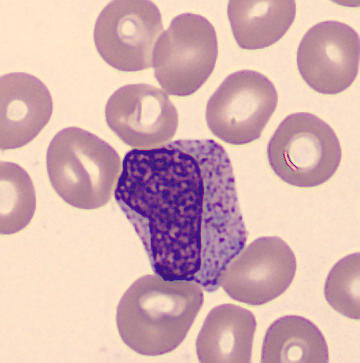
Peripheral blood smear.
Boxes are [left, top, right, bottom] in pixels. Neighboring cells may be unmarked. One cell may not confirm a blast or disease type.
[110, 135, 247, 292]: metamyelocyte